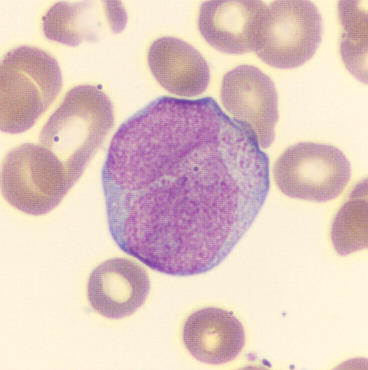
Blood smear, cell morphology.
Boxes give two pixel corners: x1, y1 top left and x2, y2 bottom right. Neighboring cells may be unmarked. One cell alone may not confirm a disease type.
x1=96 y1=93 x2=272 y2=279: acute promyelocytic leukemia (AML-M3) cell